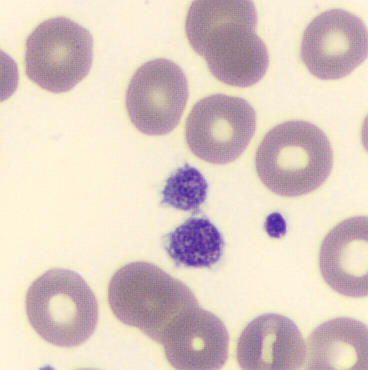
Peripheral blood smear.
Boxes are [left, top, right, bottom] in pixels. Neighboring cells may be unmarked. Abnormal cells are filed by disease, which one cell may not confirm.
Giant platelet: [161, 216, 227, 268]